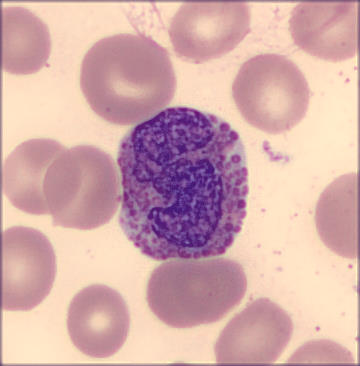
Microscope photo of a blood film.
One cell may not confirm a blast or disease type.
The cell is an eosinophil.